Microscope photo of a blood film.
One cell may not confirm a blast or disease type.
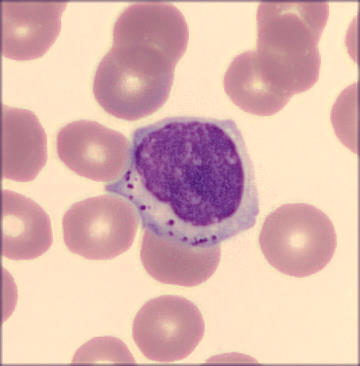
Large granular lymphocyte.